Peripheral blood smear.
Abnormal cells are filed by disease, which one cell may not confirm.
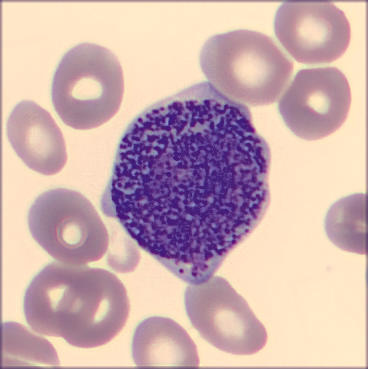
The cell is a promyelocyte.